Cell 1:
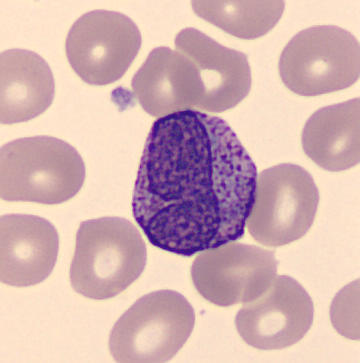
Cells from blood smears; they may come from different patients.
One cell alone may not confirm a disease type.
Metamyelocyte.
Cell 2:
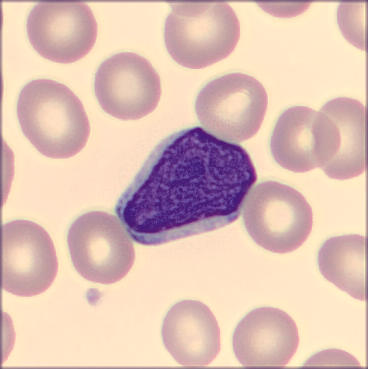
Chronic lymphocytic leukemia cell.
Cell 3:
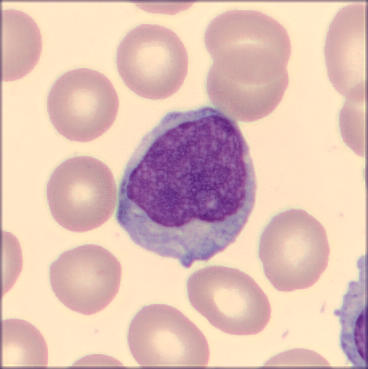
Hyperbasophilic/activated lymphocyte.
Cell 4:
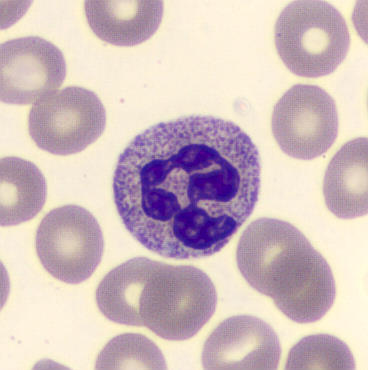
Neutrophil.
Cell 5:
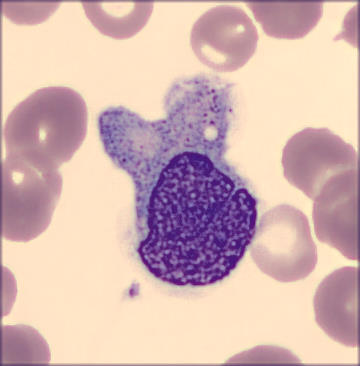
Monocyte.
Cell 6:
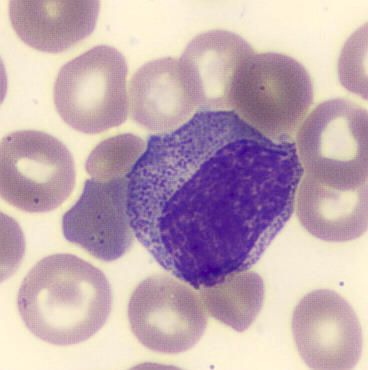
Promyelocyte.